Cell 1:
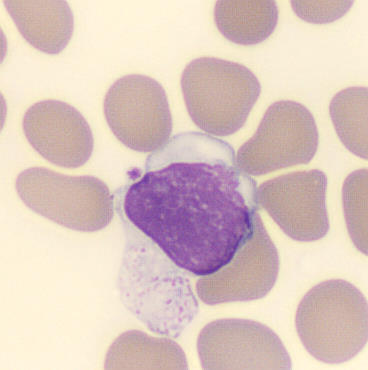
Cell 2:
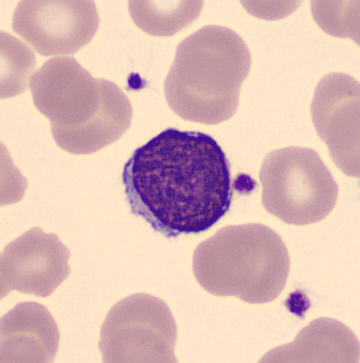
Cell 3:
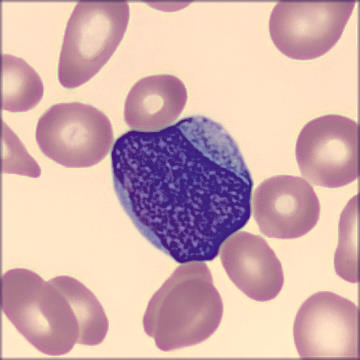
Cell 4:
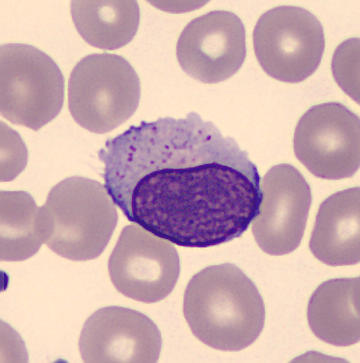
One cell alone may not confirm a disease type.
Separate pictures from peripheral blood smears.
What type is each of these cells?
Cell 1: large granular lymphocyte
Cell 2: marginal zone lymphoma cell
Cell 3: undifferentiated blast
Cell 4: large granular lymphocyte